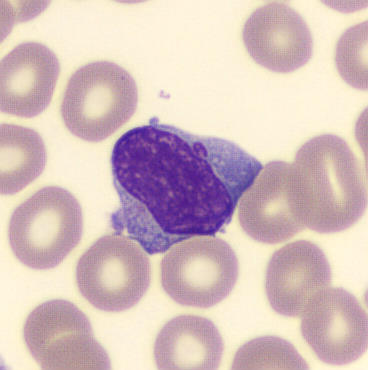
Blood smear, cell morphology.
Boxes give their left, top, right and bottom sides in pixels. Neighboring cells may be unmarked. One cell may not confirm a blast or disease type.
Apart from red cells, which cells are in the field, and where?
Hyperbasophilic/activated lymphocyte: left=107, top=119, right=261, bottom=257